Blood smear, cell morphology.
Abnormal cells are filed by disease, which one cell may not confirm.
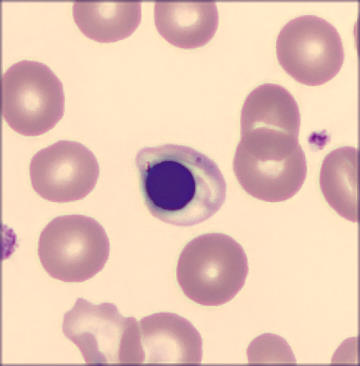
Erythroblast.